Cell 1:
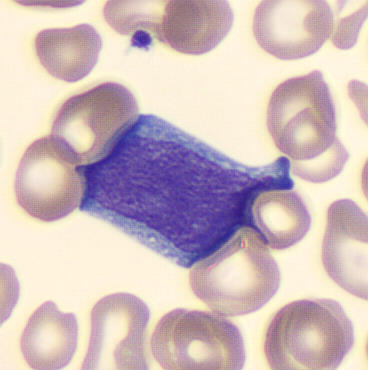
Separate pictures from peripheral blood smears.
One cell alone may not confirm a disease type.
Undifferentiated blast.
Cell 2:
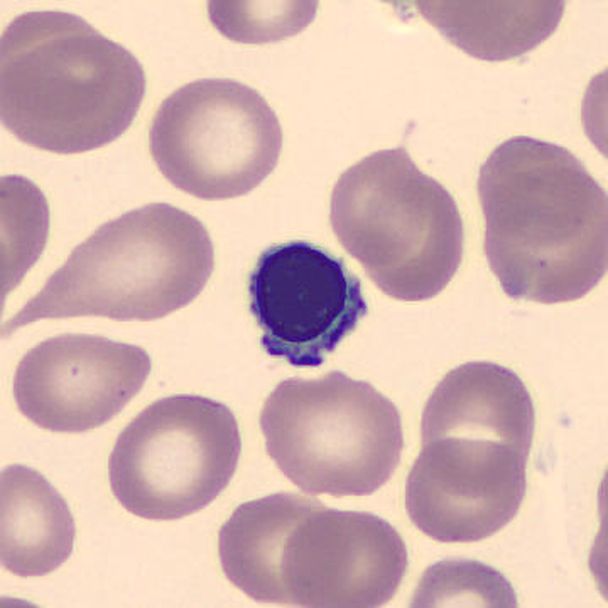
Erythroblast.
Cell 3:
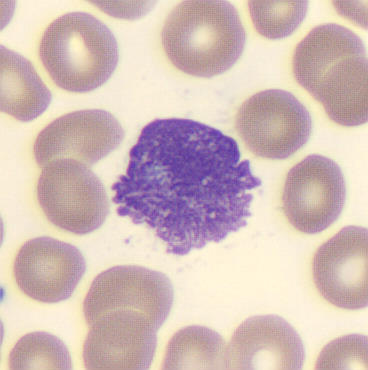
Lysed cell.
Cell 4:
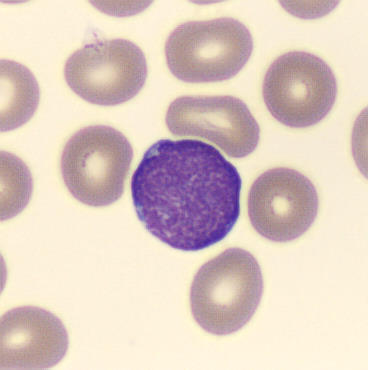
Undifferentiated blast.